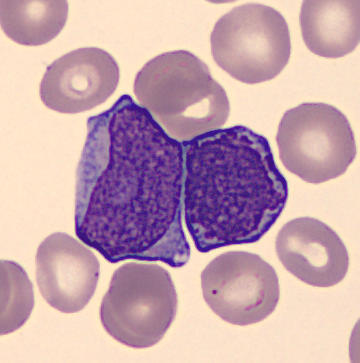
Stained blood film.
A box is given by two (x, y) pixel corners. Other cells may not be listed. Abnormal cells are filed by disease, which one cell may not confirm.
(72, 93)-(187, 270): myeloblast
(184, 129)-(269, 235): myeloblast